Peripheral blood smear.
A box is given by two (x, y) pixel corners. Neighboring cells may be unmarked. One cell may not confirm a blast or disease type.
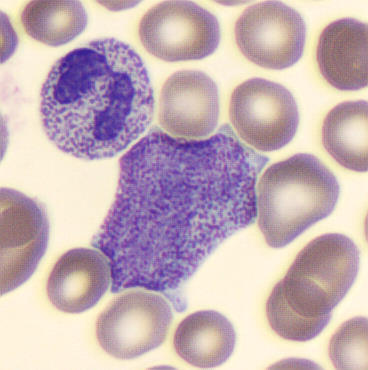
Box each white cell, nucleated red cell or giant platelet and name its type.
Neutrophil: (38, 36)-(156, 164)
Promyelocyte: (90, 118)-(262, 308)